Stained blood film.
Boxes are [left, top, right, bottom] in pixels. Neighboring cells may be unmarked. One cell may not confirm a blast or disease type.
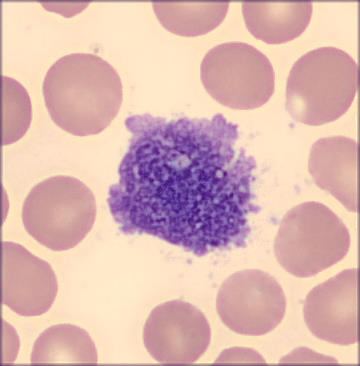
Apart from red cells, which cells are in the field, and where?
Lysed cell: [105, 111, 259, 259]